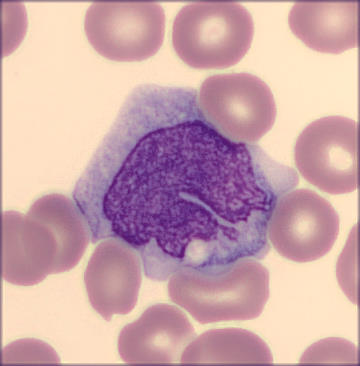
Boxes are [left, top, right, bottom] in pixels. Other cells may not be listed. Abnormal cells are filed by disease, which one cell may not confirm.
Blood smear, cell morphology.
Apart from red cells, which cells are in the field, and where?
Monocyte: [73, 85, 279, 282]